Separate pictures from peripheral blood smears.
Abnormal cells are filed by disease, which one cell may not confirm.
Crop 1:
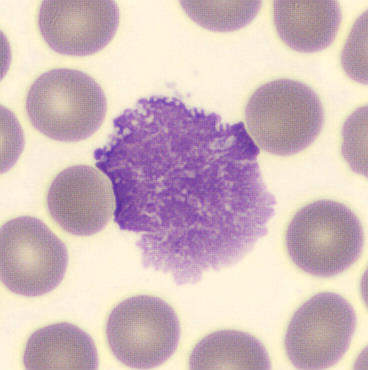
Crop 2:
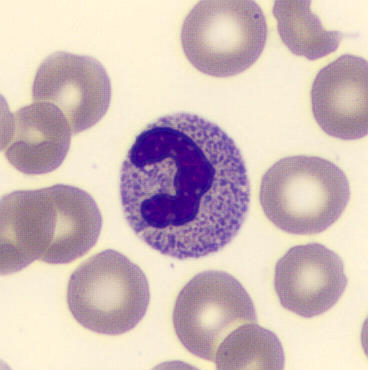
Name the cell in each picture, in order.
Crop 1: lysed cell
Crop 2: neutrophil